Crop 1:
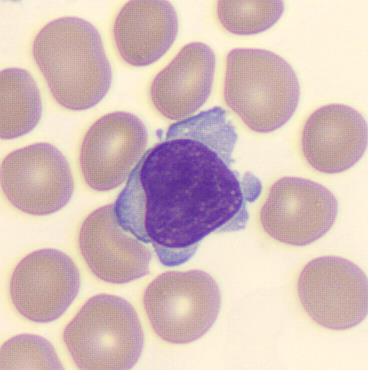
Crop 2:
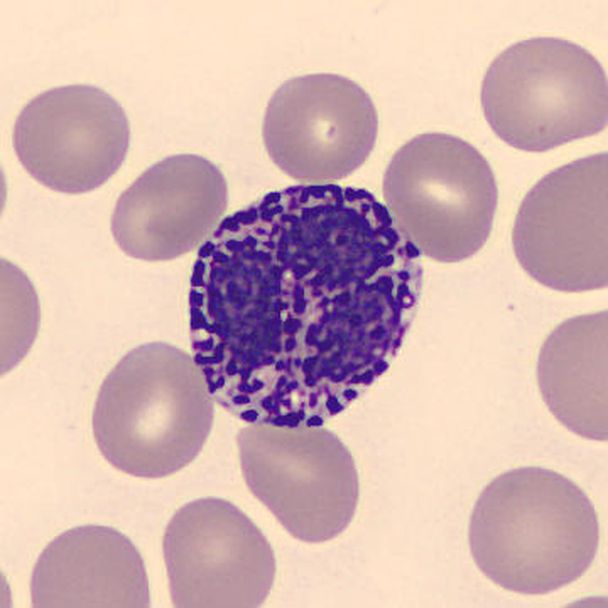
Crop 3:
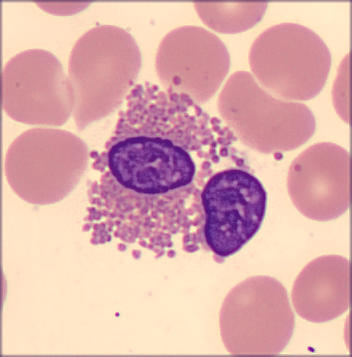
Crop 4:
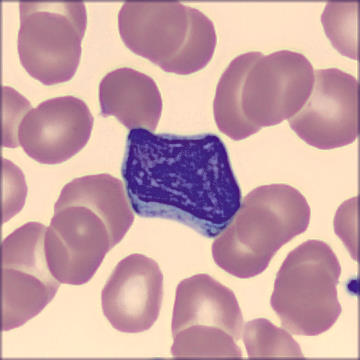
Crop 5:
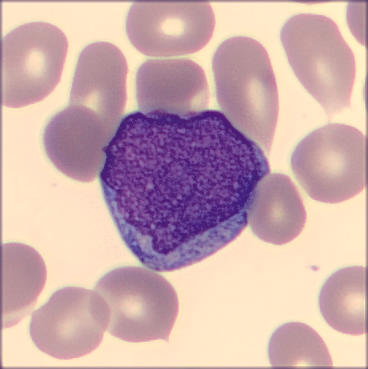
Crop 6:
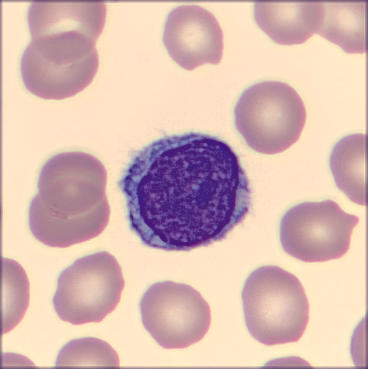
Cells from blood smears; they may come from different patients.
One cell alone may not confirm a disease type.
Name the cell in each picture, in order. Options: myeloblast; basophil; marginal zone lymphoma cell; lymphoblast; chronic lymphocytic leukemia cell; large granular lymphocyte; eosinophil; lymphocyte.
Crop 1: chronic lymphocytic leukemia cell
Crop 2: basophil
Crop 3: eosinophil
Crop 4: chronic lymphocytic leukemia cell
Crop 5: myeloblast
Crop 6: lymphocyte